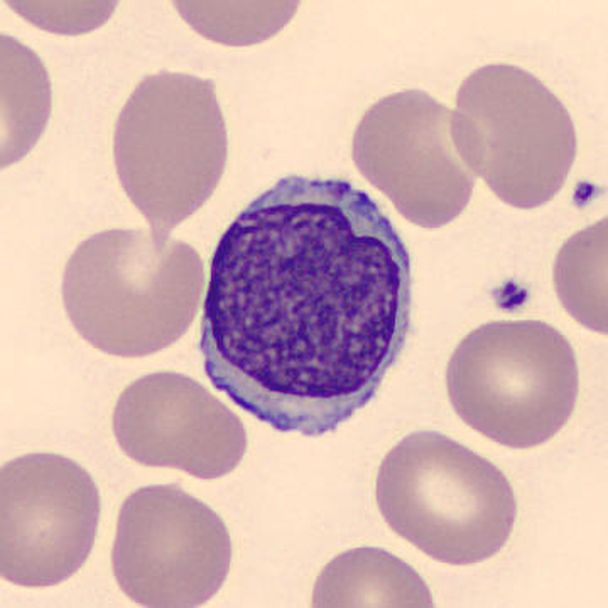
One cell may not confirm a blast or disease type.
Blood smear, cell morphology.
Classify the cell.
Marginal zone lymphoma cell.